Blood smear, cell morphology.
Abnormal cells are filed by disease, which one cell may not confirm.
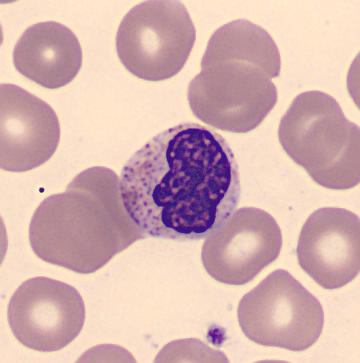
Metamyelocyte.